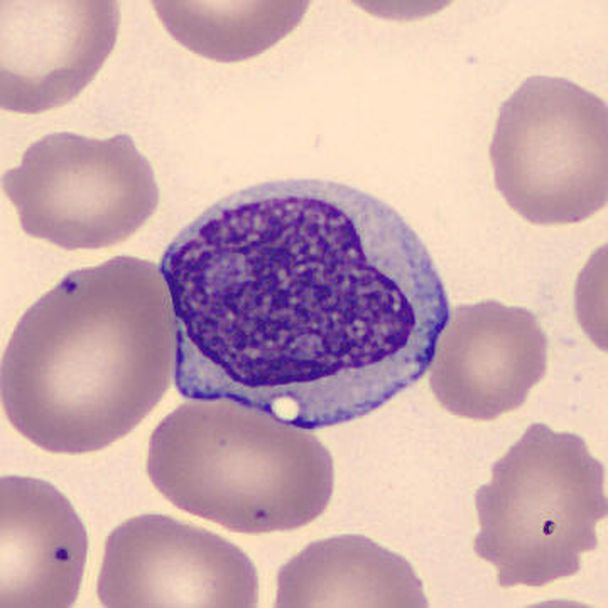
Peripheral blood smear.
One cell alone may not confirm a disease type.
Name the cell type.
Hyperbasophilic/activated lymphocyte.